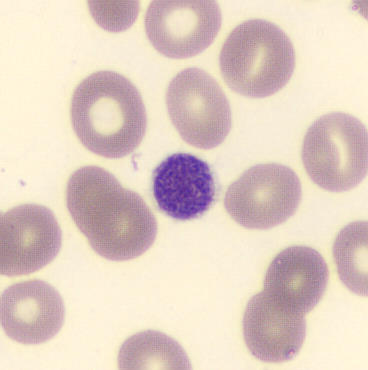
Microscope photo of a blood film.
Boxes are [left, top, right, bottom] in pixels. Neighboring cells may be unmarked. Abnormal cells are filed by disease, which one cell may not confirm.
Giant platelet: [150, 153, 221, 221]